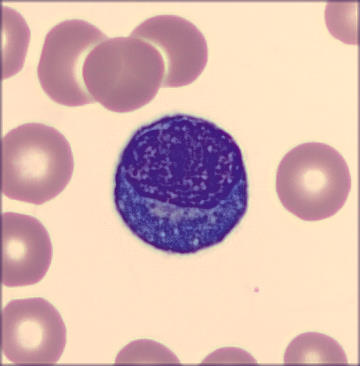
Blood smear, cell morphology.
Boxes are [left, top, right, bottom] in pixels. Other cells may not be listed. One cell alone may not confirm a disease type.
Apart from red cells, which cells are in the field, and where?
Hyperbasophilic/activated lymphocyte: [109, 111, 251, 258]